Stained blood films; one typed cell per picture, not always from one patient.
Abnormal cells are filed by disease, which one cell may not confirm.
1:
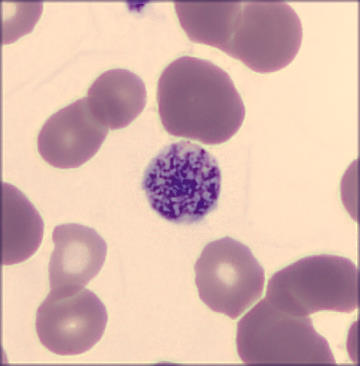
Giant platelet.
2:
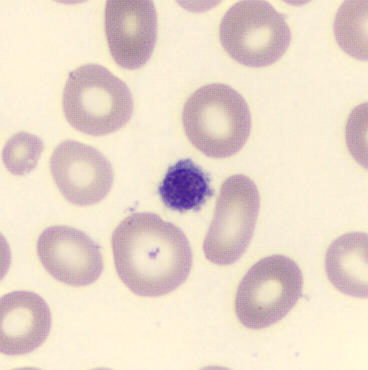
Giant platelet.
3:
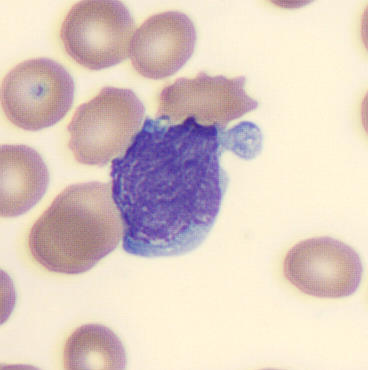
Lymphoblast.
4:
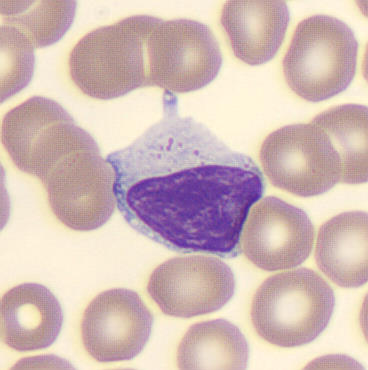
Large granular lymphocyte.
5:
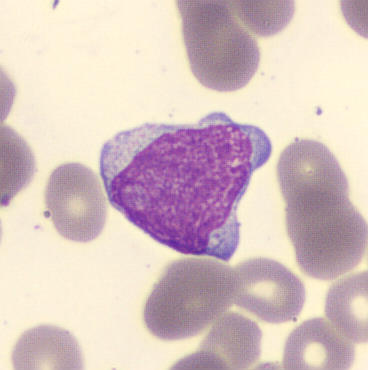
Monoblast.
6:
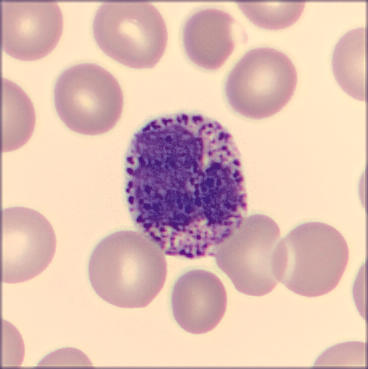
Basophil.
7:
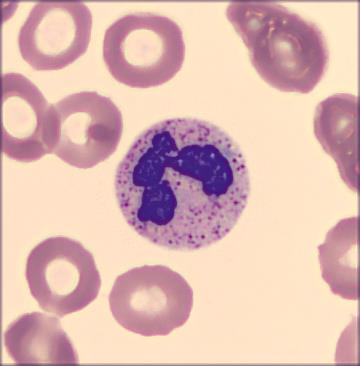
Neutrophil.
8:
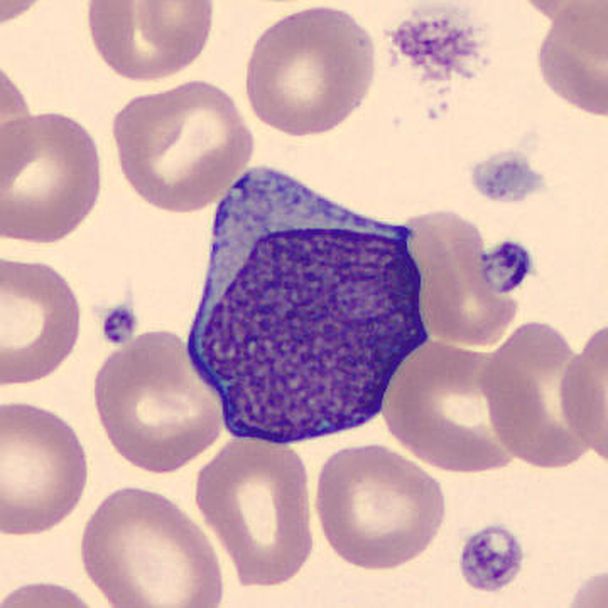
Myeloblast.